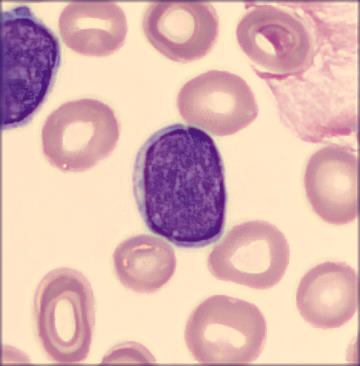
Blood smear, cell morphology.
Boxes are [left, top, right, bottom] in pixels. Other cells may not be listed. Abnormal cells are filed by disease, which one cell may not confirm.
Chronic lymphocytic leukemia cell: [130, 121, 229, 248]